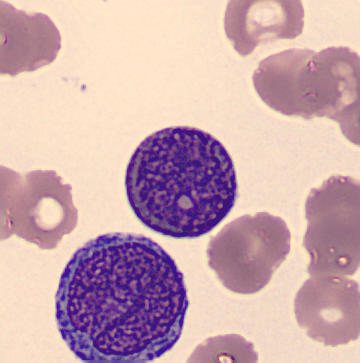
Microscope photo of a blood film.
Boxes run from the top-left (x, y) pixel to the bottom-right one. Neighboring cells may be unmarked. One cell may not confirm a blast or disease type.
Monoblast: (50, 230) to (190, 363)
Monoblast: (122, 123) to (239, 240)